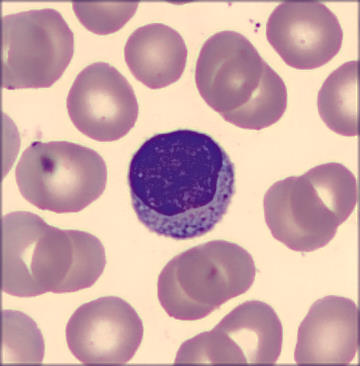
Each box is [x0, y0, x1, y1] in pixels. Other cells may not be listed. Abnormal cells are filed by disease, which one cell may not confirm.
Blood smear, cell morphology.
Large granular lymphocyte: [126, 126, 236, 241]